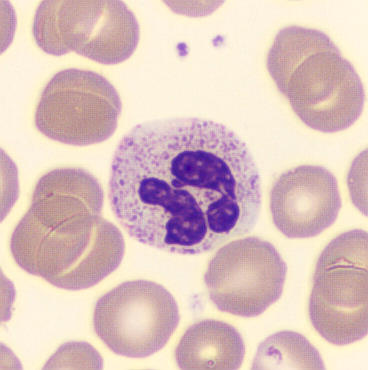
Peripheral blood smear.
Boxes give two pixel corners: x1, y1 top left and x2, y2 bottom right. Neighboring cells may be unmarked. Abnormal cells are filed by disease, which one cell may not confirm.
x1=107 y1=113 x2=265 y2=259: neutrophil